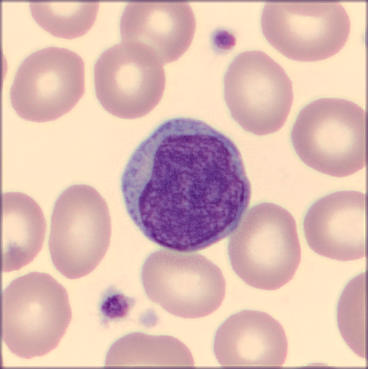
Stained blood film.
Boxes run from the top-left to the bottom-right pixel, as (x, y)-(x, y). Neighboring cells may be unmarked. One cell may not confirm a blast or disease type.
Hyperbasophilic/activated lymphocyte: (119, 114)-(250, 253)